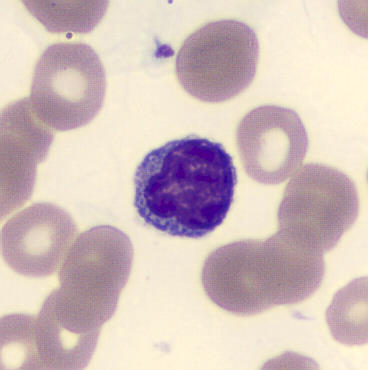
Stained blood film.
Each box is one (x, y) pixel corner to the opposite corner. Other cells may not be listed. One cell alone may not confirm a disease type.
Lymphocyte: (130, 132) to (239, 241)